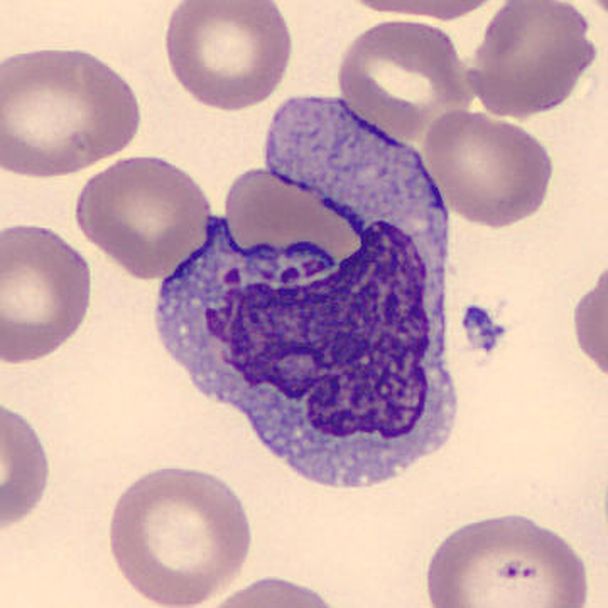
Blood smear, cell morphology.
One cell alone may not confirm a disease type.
Classified as a monoblast.